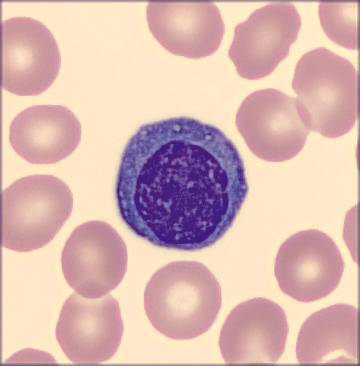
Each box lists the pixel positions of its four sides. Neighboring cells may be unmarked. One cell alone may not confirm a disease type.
Peripheral blood smear.
Hyperbasophilic/activated lymphocyte: left=112, top=115, right=250, bottom=254